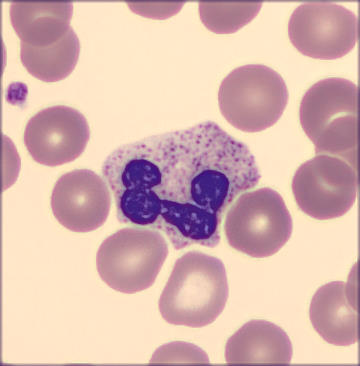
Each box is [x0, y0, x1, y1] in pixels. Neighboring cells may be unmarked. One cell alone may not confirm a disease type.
Peripheral blood smear.
[102, 118, 260, 251]: neutrophil